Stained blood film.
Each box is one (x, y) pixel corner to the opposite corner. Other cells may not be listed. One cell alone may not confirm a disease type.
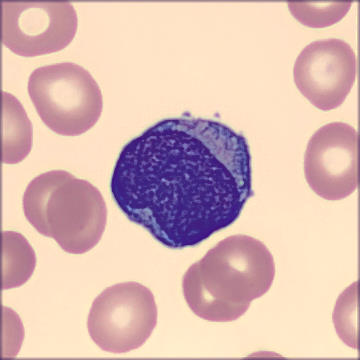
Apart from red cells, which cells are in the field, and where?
Acute promyelocytic leukemia (AML-M3) cell: (110, 112) to (255, 251)